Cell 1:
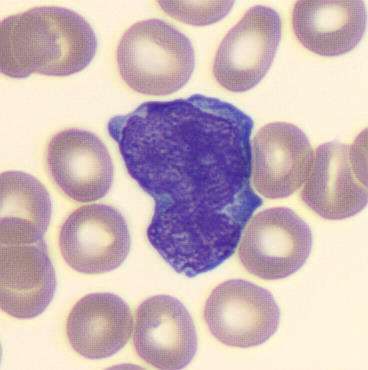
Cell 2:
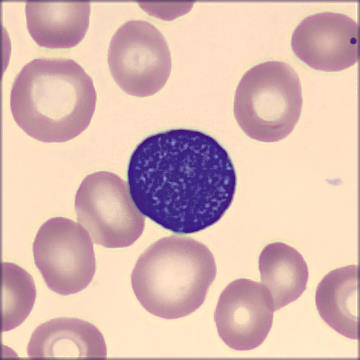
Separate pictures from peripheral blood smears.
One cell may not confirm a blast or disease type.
Cell 1: mantle cell lymphoma cell
Cell 2: undifferentiated blast